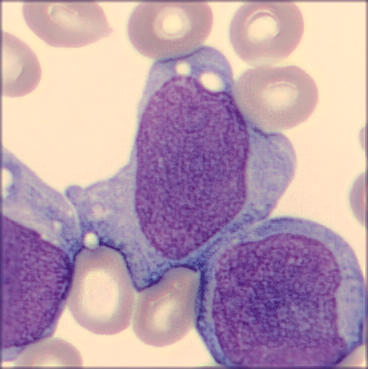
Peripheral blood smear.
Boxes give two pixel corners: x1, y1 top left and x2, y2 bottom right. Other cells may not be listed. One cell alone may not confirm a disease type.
3 cells are marked: monoblast (2) and monocyte (1).
Monocyte: x1=0 y1=133 x2=81 y2=358
Monoblast: x1=105 y1=50 x2=289 y2=282
Monoblast: x1=188 y1=222 x2=348 y2=367